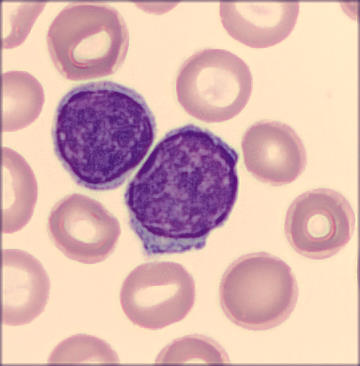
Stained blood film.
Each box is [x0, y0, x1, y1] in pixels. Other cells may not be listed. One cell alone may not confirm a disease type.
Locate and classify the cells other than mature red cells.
Chronic lymphocytic leukemia cell: [51, 79, 155, 190]
Chronic lymphocytic leukemia cell: [124, 122, 240, 258]